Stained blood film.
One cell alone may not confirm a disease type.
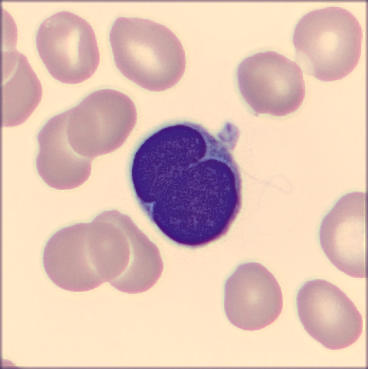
Classified as a Sézary cell.